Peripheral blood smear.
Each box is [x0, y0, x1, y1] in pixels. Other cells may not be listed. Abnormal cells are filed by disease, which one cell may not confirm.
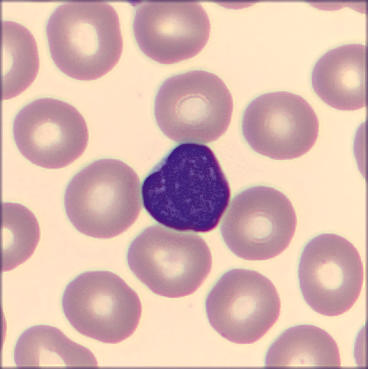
Follicular lymphoma cell: [138, 139, 232, 233]